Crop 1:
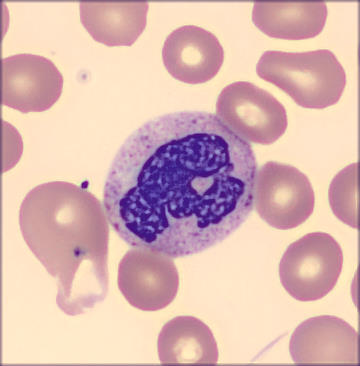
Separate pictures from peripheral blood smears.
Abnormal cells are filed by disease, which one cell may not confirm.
Neutrophil.
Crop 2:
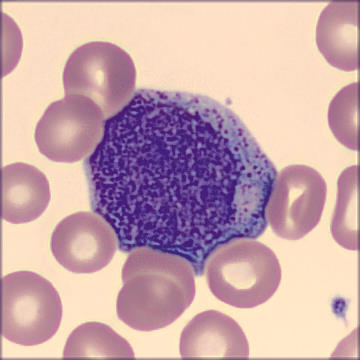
Promyelocyte.